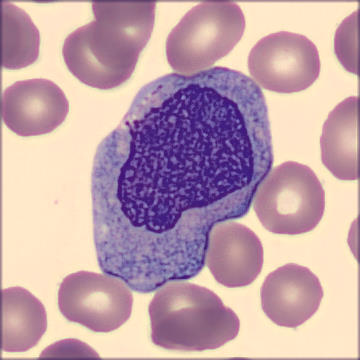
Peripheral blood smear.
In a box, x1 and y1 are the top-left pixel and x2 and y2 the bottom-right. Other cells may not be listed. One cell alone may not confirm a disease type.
x1=88 y1=58 x2=277 y2=294: acute promyelocytic leukemia (AML-M3) cell